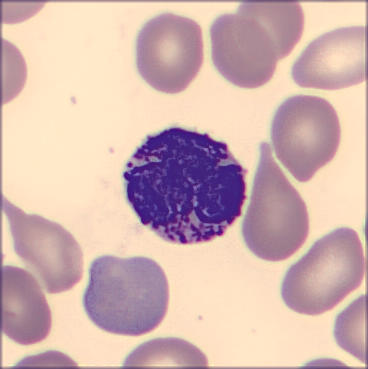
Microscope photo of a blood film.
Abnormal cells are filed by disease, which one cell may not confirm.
This is a basophil.